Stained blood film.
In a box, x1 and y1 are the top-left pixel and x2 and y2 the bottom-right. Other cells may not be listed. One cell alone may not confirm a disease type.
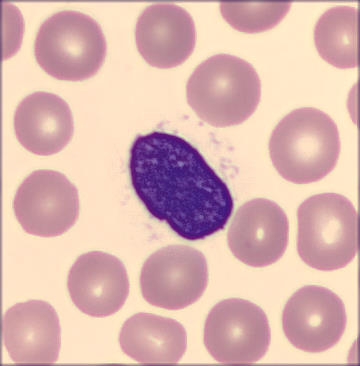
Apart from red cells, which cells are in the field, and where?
Lysed cell: x1=126 y1=127 x2=234 y2=240